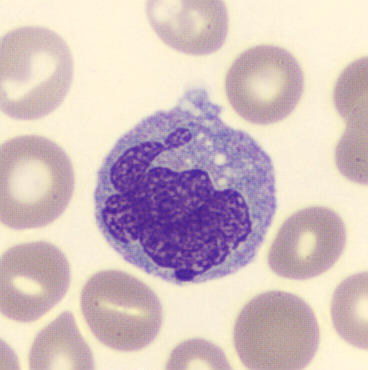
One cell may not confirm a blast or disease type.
Microscope photo of a blood film.
Monocyte.